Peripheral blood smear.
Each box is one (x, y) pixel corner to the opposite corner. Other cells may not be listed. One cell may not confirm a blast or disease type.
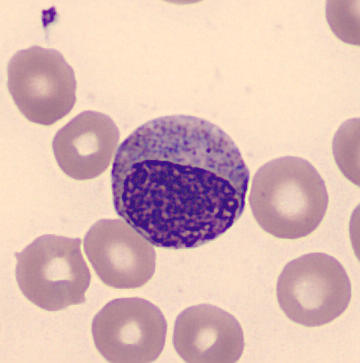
(108, 113) to (248, 252): myelocyte